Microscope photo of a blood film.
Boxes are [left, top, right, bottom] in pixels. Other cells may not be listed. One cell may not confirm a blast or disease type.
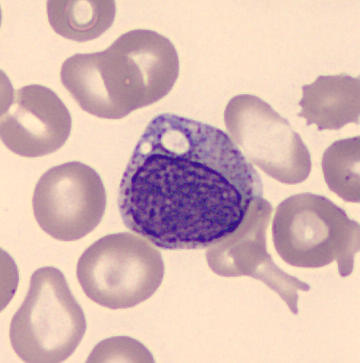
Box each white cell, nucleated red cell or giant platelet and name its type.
Myelocyte: [115, 114, 266, 253]